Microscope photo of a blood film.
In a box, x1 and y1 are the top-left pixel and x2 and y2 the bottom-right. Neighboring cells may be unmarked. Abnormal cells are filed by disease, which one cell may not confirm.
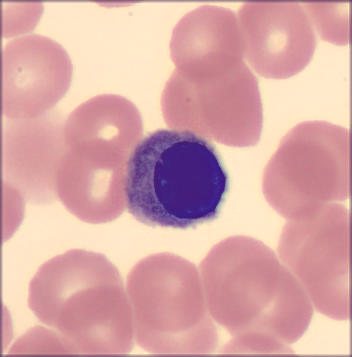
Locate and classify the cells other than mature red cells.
Erythroblast: x1=124 y1=128 x2=230 y2=231